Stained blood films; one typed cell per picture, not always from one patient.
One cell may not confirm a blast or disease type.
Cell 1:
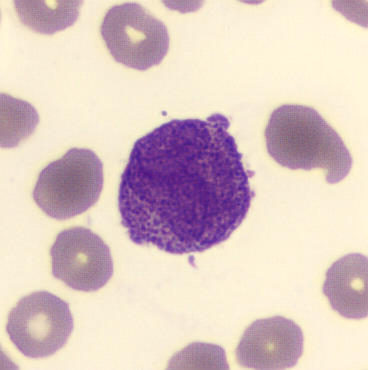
Acute promyelocytic leukemia (AML-M3) cell.
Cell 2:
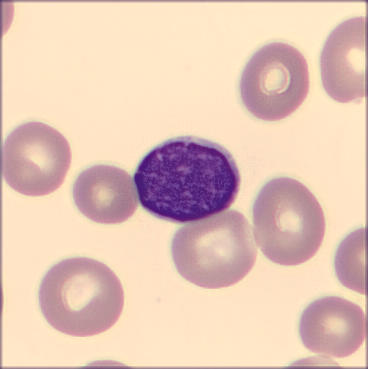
Lymphoblast.
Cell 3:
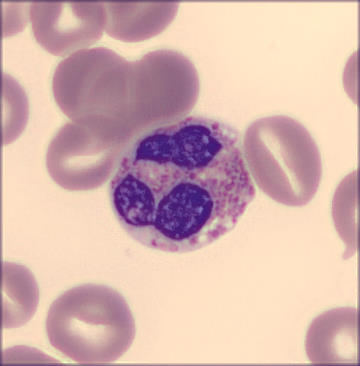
Eosinophil.
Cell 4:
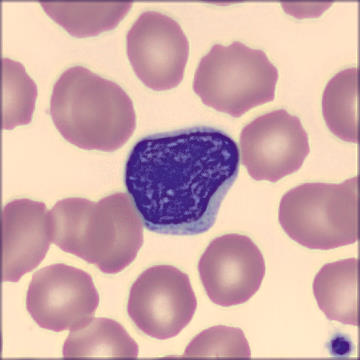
Chronic lymphocytic leukemia cell.